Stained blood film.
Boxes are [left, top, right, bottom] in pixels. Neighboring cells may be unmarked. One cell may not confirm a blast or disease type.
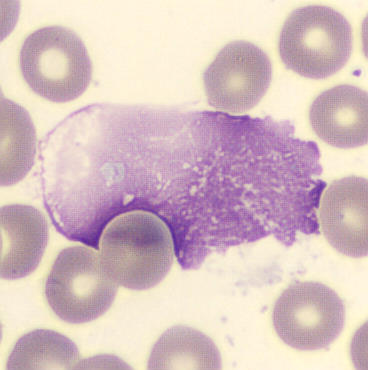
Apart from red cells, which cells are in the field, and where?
Lysed cell: [53, 108, 330, 271]